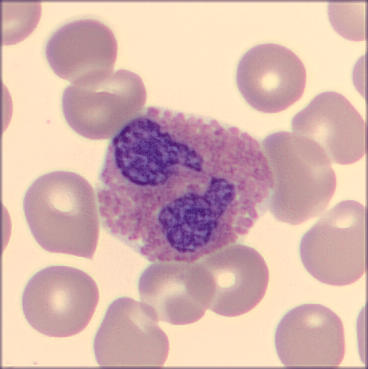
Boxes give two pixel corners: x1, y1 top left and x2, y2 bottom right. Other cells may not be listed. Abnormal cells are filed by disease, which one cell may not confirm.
Microscope photo of a blood film.
x1=96 y1=103 x2=269 y2=262: eosinophil